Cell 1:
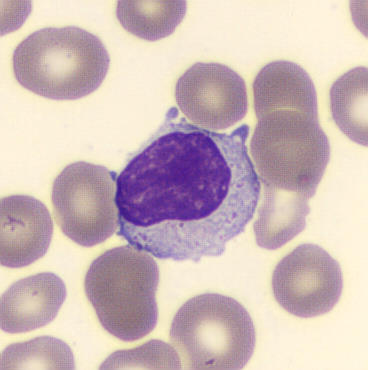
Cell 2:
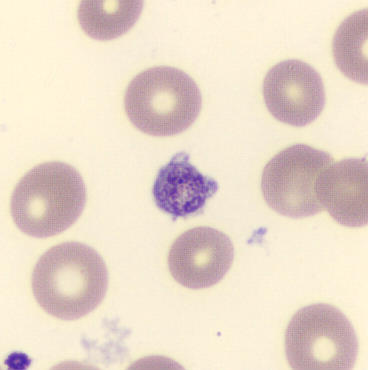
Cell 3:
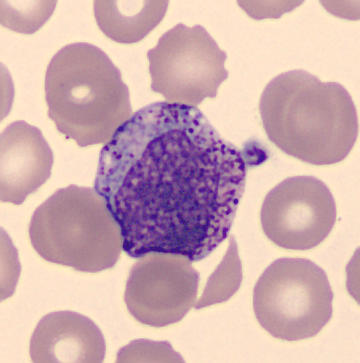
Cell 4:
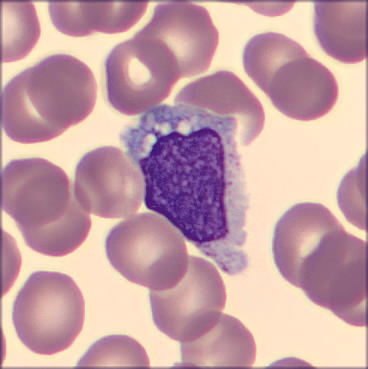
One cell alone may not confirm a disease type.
Stained blood films; one typed cell per picture, not always from one patient.
Cell 1: large granular lymphocyte
Cell 2: giant platelet
Cell 3: myelocyte
Cell 4: large granular lymphocyte